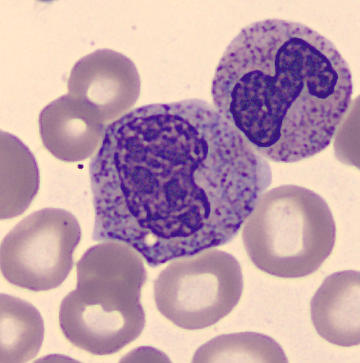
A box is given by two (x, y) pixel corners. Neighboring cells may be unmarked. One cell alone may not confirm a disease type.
Microscope photo of a blood film.
Myelocyte: (89, 97)-(265, 266)